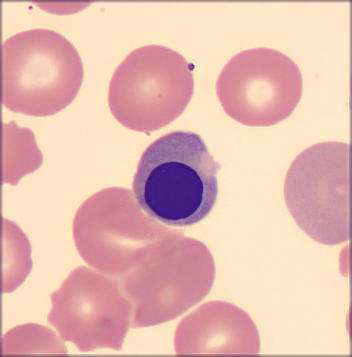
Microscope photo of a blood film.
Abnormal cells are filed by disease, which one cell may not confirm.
Classified as an erythroblast.